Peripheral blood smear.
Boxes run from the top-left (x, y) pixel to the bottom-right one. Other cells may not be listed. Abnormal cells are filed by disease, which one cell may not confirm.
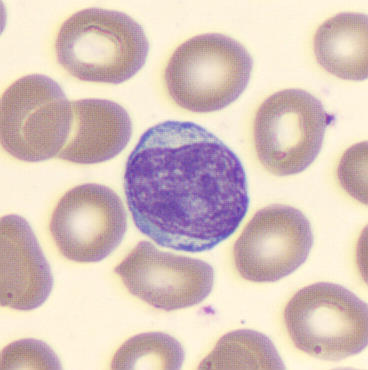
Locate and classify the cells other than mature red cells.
Chronic lymphocytic leukemia cell: (121, 116) to (252, 257)